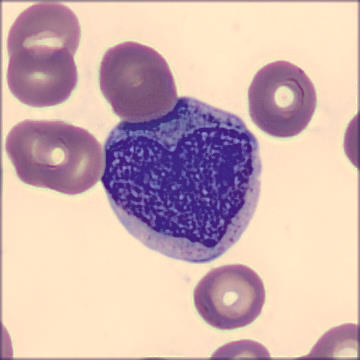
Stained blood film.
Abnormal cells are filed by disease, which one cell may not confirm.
The cell is an acute promyelocytic leukemia (AML-M3) cell.